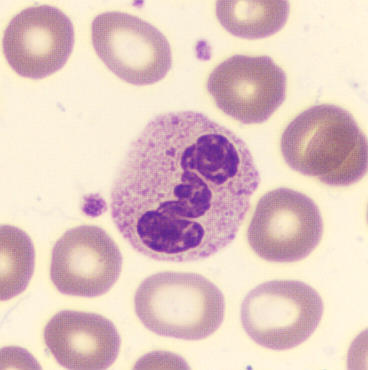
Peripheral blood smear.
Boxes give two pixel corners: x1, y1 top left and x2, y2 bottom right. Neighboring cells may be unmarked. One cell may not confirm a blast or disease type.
x1=110 y1=109 x2=261 y2=265: neutrophil